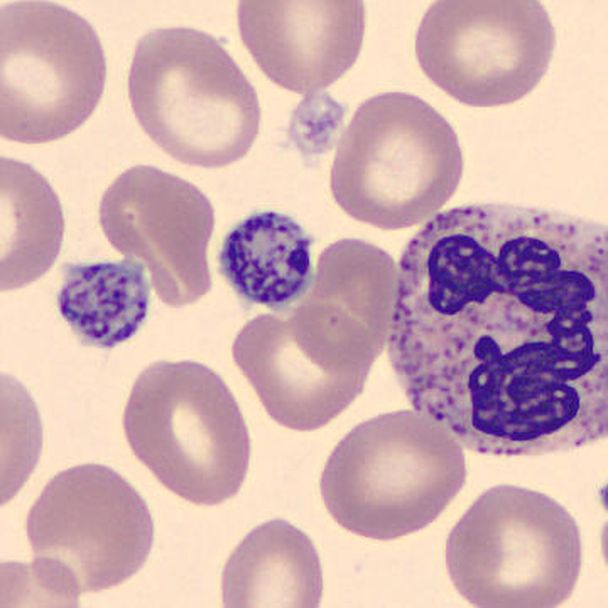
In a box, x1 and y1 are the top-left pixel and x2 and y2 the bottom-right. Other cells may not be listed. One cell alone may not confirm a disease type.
Stained blood film.
x1=385 y1=198 x2=608 y2=459: neutrophil